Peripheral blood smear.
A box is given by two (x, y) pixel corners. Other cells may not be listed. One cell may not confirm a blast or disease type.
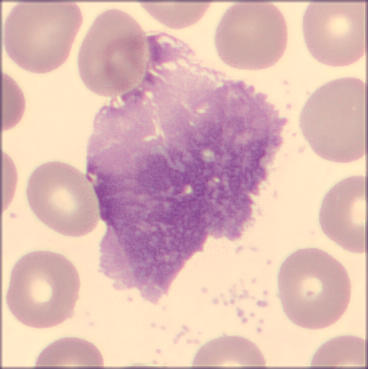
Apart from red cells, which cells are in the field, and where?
Lysed cell: (88, 30)-(279, 304)